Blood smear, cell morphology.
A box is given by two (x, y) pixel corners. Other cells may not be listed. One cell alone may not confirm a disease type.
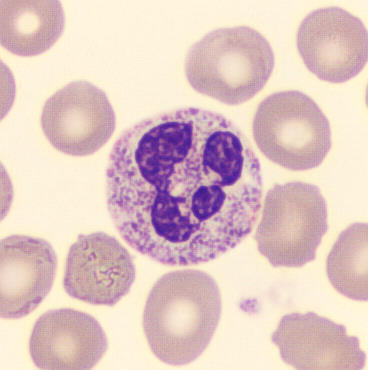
Neutrophil: (102, 104)-(262, 268)